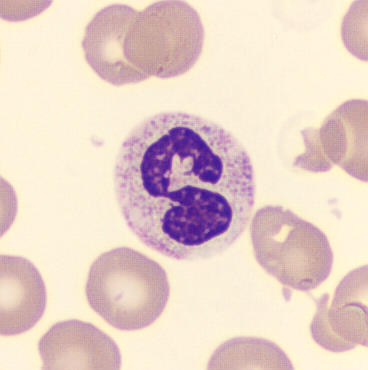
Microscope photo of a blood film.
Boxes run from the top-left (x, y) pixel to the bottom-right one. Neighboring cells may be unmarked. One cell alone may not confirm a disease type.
(113, 107) to (257, 261): neutrophil